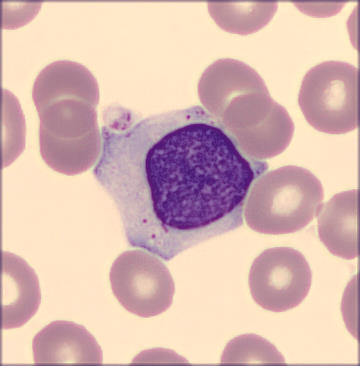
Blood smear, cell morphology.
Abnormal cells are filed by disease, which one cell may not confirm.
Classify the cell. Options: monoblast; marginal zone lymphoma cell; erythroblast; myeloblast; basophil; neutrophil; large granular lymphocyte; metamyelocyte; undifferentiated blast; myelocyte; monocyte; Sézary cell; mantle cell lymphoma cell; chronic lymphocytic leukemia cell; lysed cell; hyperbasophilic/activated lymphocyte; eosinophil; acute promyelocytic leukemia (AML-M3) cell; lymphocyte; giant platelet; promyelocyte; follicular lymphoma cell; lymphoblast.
This is a large granular lymphocyte.